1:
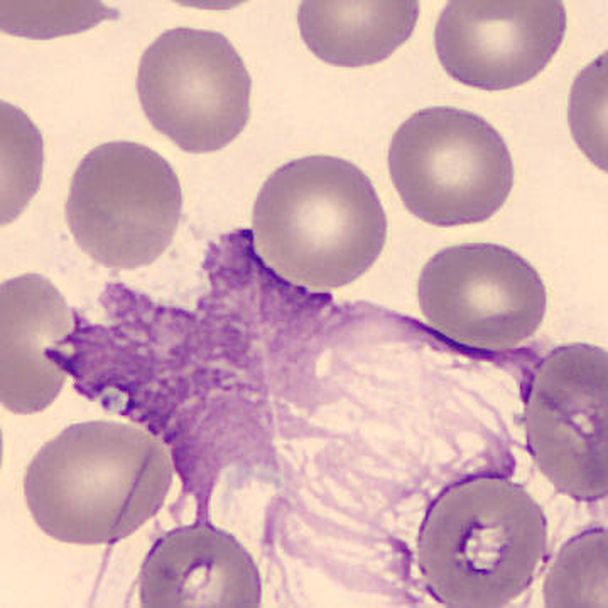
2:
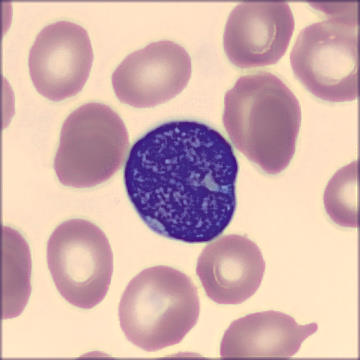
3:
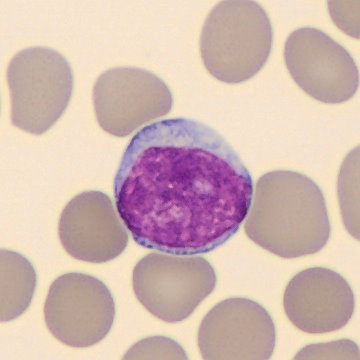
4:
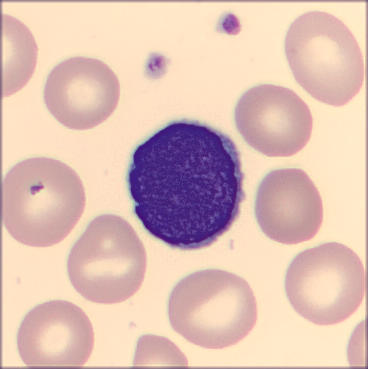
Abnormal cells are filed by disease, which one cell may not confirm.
Stained blood films; one typed cell per picture, not always from one patient.
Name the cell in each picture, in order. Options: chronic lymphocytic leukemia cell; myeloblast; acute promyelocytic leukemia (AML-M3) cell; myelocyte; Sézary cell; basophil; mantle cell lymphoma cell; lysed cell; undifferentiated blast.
1: lysed cell
2: undifferentiated blast
3: chronic lymphocytic leukemia cell
4: Sézary cell